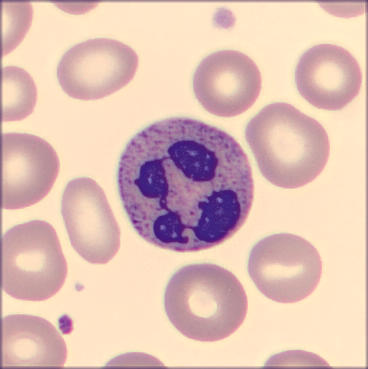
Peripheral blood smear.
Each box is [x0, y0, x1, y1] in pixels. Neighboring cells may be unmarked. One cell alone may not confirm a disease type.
Neutrophil: [114, 115, 255, 254]